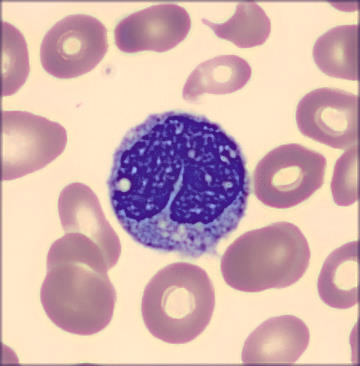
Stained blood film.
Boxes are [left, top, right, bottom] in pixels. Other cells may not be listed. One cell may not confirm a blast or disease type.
[104, 107, 250, 258]: monocyte